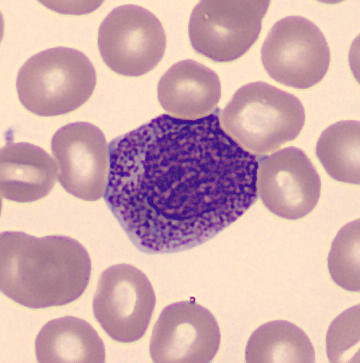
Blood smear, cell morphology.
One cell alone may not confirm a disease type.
Cell type: promyelocyte.